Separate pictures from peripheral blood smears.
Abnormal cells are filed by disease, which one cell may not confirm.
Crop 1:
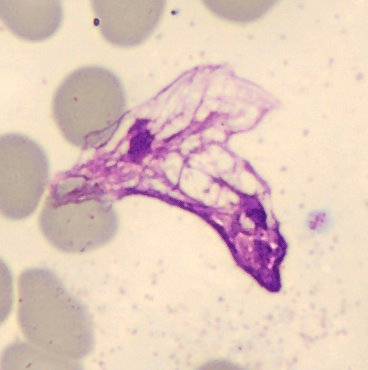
Lysed cell.
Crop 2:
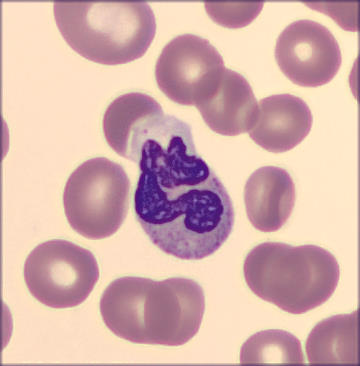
Neutrophil.
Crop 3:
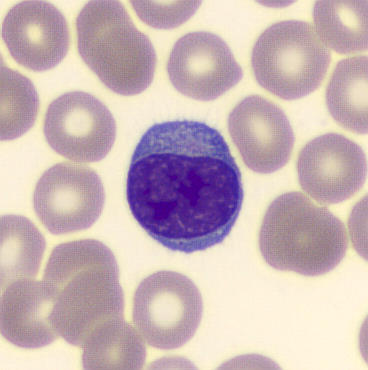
Hyperbasophilic/activated lymphocyte.
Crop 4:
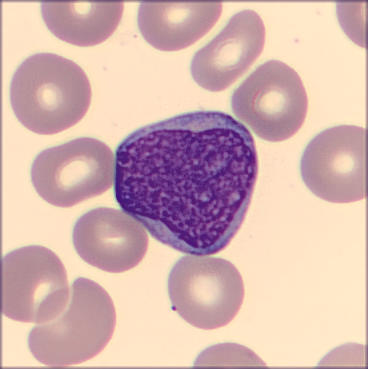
Lymphoblast.